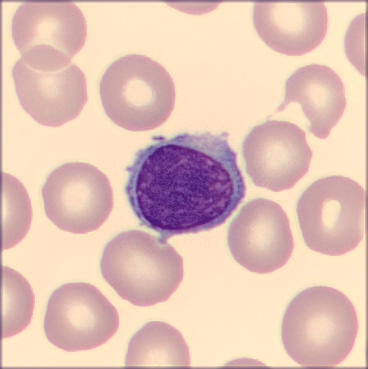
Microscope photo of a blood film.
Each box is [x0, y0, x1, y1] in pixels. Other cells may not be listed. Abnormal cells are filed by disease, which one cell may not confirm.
Lymphocyte: [125, 130, 245, 235]